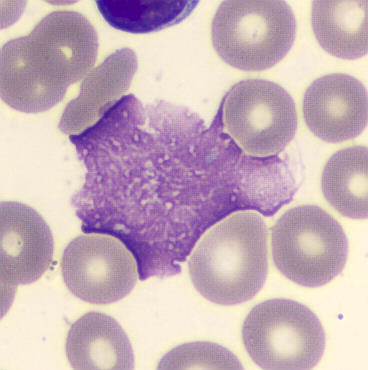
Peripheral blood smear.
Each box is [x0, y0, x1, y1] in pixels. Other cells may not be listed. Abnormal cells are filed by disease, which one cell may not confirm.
[68, 97, 273, 282]: lysed cell